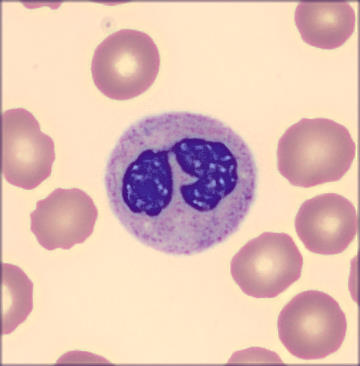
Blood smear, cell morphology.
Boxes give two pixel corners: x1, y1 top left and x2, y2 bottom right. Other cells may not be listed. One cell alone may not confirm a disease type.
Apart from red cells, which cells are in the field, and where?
Neutrophil: x1=104 y1=108 x2=258 y2=256